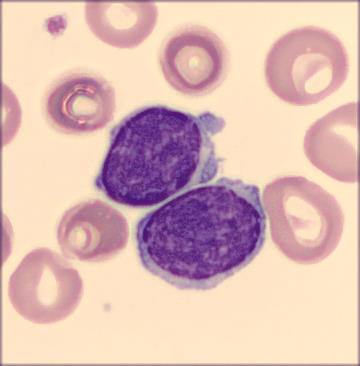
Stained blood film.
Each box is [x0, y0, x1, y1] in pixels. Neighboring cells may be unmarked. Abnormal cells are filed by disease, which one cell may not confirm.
Chronic lymphocytic leukemia cell: [94, 100, 216, 209]
Chronic lymphocytic leukemia cell: [133, 175, 269, 292]